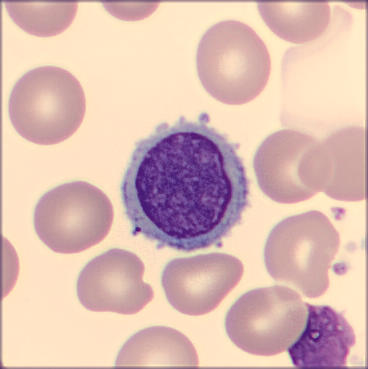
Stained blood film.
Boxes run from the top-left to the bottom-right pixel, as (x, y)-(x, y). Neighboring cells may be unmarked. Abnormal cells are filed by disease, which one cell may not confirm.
(121, 115)-(250, 253): lymphocyte